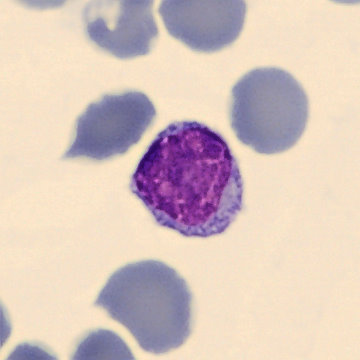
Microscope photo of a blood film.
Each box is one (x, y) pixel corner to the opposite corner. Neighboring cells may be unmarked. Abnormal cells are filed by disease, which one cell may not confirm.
Chronic lymphocytic leukemia cell: (131, 117) to (246, 240)